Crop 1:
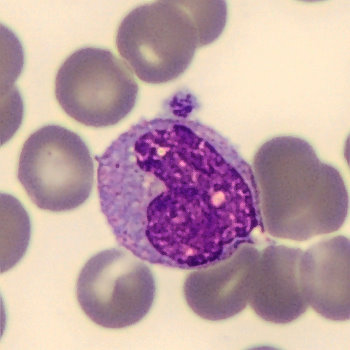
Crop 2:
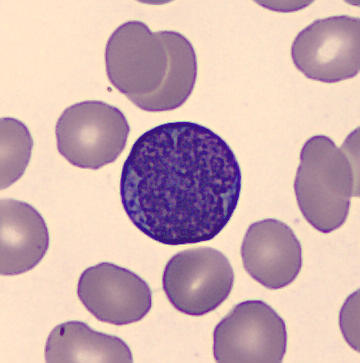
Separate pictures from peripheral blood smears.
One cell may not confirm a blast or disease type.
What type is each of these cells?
Crop 1: monocyte
Crop 2: undifferentiated blast